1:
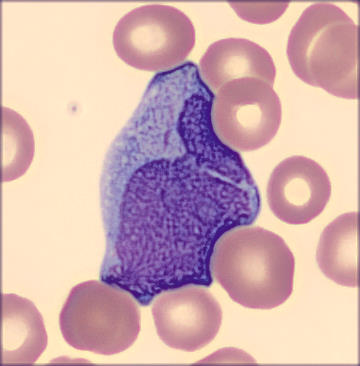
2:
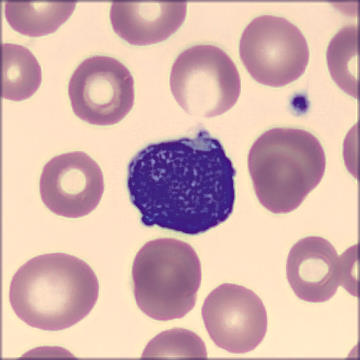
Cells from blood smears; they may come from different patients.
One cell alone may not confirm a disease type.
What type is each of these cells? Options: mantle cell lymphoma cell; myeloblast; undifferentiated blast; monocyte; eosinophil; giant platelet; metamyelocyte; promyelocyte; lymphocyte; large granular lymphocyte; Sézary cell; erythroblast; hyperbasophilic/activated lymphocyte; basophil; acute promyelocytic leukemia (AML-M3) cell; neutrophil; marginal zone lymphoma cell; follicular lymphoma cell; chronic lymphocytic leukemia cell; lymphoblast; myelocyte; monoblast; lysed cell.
1: myeloblast
2: lymphoblast